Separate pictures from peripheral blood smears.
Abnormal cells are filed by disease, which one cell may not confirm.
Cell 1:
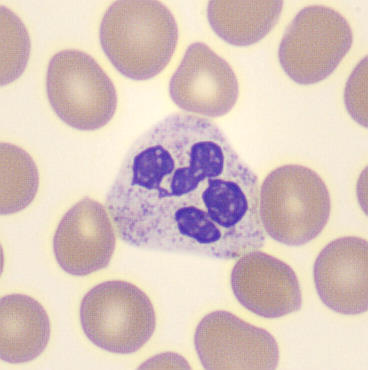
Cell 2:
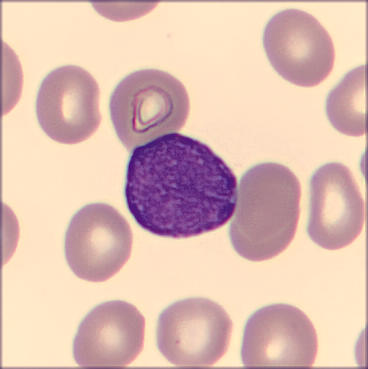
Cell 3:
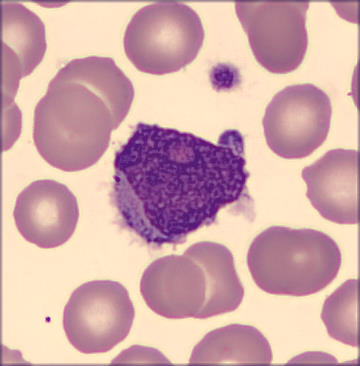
Cell 1: neutrophil
Cell 2: lymphoblast
Cell 3: mantle cell lymphoma cell